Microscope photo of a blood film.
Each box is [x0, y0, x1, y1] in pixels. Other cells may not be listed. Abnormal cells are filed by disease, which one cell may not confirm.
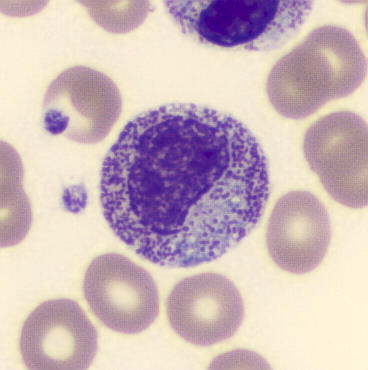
Promyelocyte: [96, 98, 275, 271]